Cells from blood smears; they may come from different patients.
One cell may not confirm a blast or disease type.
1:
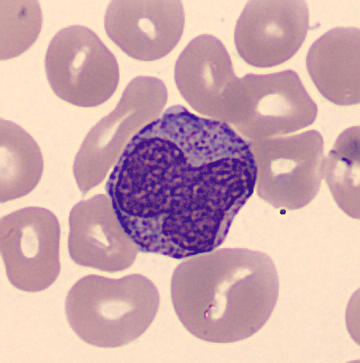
Metamyelocyte.
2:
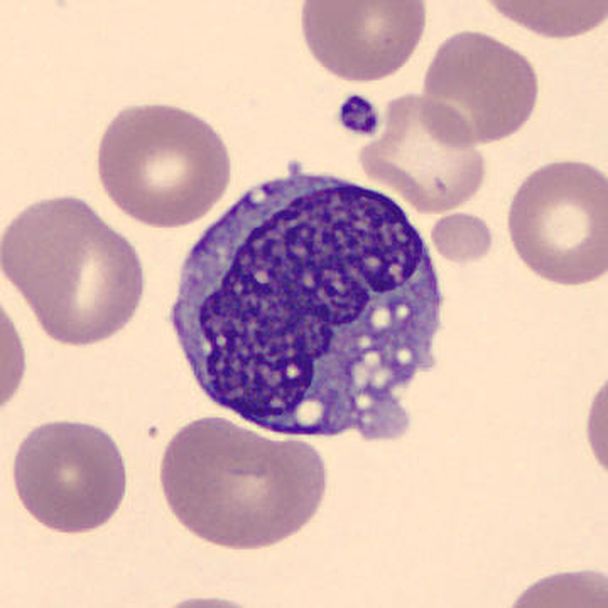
Monocyte.
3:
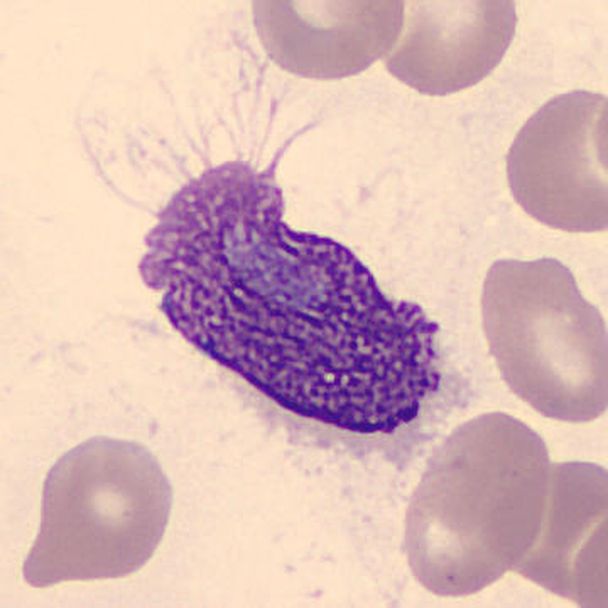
Lysed cell.